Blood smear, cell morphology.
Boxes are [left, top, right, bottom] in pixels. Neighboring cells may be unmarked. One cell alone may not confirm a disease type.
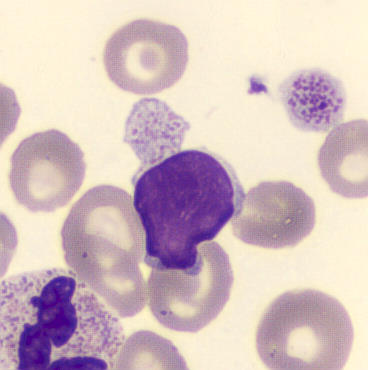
[91, 77, 239, 277]: large granular lymphocyte